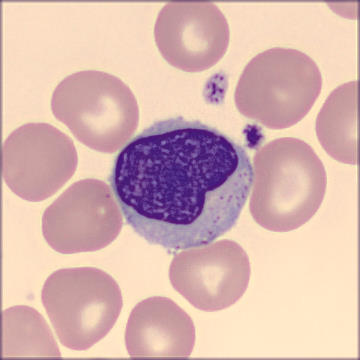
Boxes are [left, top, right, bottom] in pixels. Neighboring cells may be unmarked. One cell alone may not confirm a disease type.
Microscope photo of a blood film.
Large granular lymphocyte: [110, 115, 253, 253]